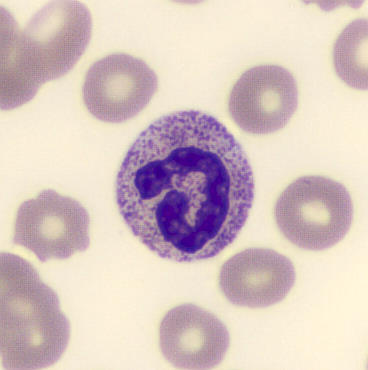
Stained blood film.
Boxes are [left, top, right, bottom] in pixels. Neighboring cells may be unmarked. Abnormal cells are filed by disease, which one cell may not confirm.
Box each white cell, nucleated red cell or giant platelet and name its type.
Neutrophil: [114, 108, 258, 266]